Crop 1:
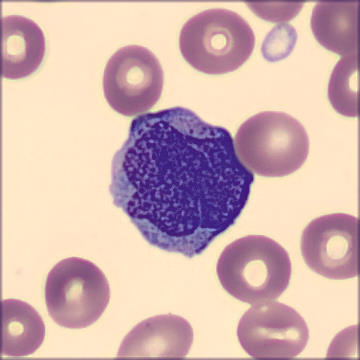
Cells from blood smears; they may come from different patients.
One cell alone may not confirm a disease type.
Acute promyelocytic leukemia (AML-M3) cell.
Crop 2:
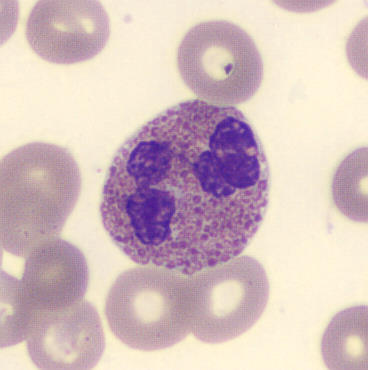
Eosinophil.